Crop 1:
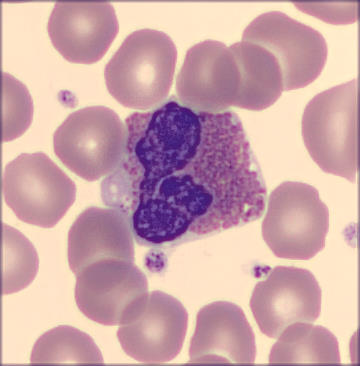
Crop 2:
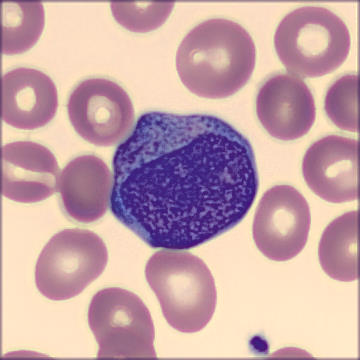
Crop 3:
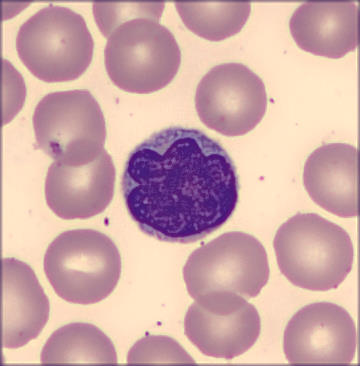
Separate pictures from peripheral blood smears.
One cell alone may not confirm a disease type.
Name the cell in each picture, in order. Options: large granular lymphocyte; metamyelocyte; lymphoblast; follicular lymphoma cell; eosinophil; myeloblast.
Crop 1: eosinophil
Crop 2: myeloblast
Crop 3: large granular lymphocyte